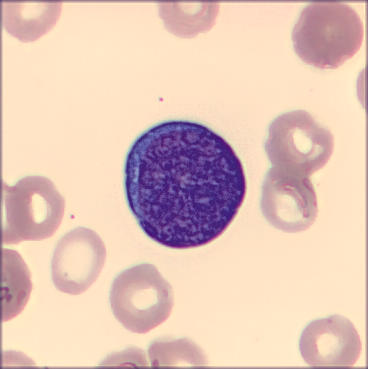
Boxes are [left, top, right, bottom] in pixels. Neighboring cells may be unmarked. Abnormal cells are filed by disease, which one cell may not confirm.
Stained blood film.
Lymphoblast: [120, 117, 248, 249]